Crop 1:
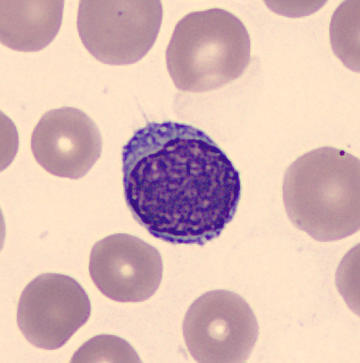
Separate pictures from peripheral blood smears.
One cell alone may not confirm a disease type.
Chronic lymphocytic leukemia cell.
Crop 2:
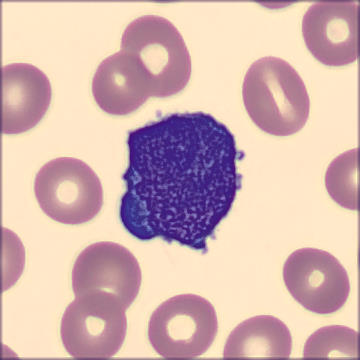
Acute promyelocytic leukemia (AML-M3) cell.
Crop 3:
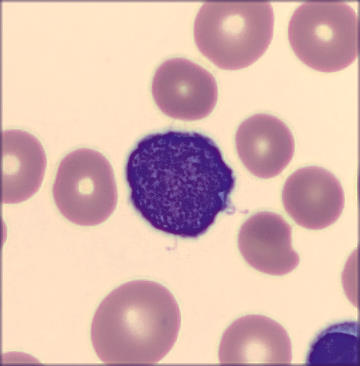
Lymphoblast.
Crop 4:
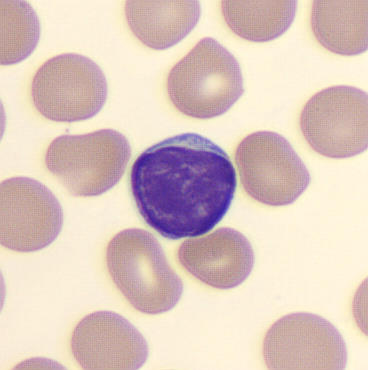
Chronic lymphocytic leukemia cell.
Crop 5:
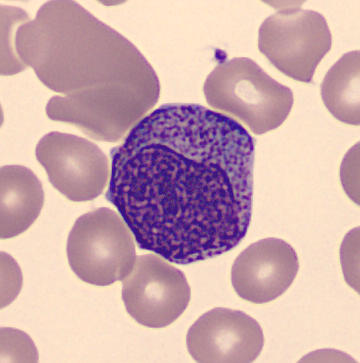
Promyelocyte.
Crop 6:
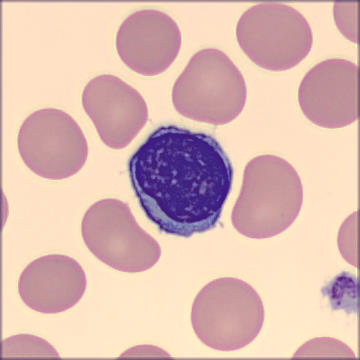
Chronic lymphocytic leukemia cell.